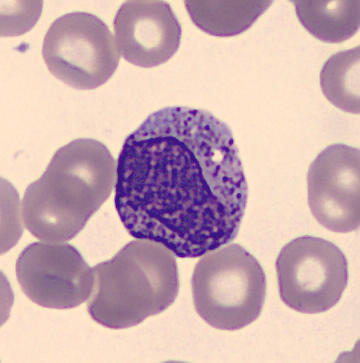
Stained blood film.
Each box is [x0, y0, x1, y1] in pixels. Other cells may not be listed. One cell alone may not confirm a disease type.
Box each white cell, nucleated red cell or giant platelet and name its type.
Myelocyte: [111, 105, 250, 259]